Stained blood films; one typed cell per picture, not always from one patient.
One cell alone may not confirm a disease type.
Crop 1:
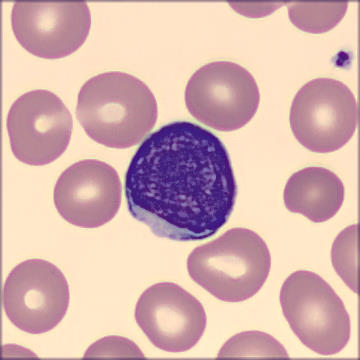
Chronic lymphocytic leukemia cell.
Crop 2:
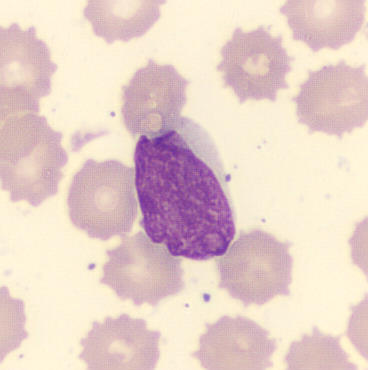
Undifferentiated blast.
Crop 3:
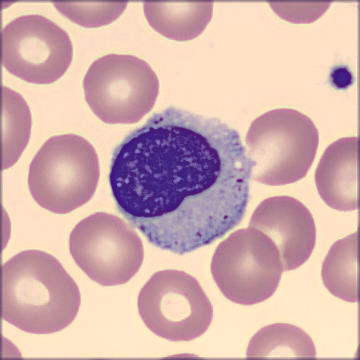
Large granular lymphocyte.